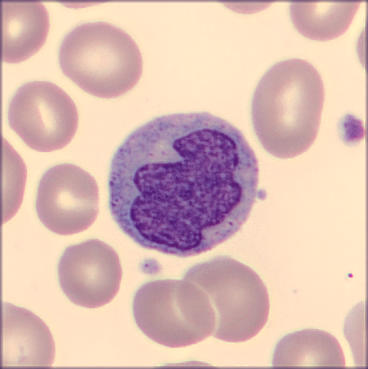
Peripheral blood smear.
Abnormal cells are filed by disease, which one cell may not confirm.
This is a monocyte.